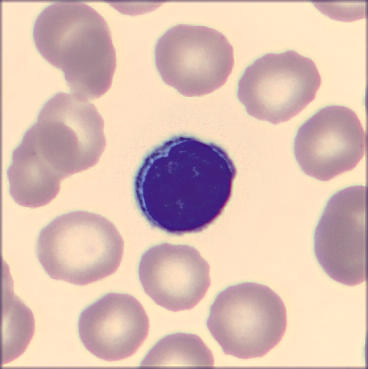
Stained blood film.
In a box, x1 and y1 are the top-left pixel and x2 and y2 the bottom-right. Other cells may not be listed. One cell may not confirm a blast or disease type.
Sézary cell: x1=132 y1=132 x2=236 y2=235